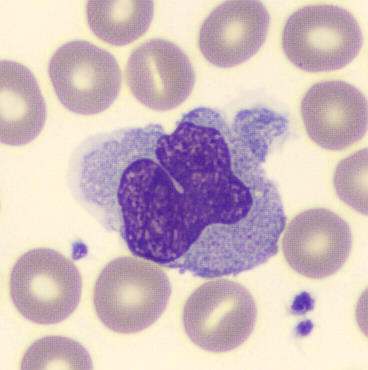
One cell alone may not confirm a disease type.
Peripheral blood smear.
Monocyte.